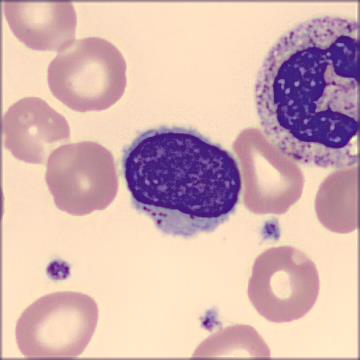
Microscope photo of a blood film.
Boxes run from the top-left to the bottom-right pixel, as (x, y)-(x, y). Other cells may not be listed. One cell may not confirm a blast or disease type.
Large granular lymphocyte: (121, 123)-(242, 238)